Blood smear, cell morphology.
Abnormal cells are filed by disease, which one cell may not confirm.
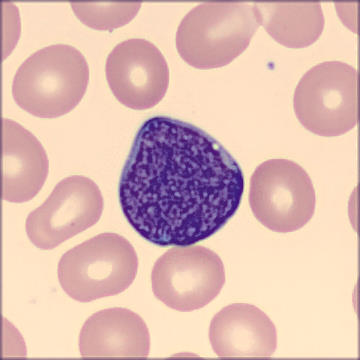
Undifferentiated blast.